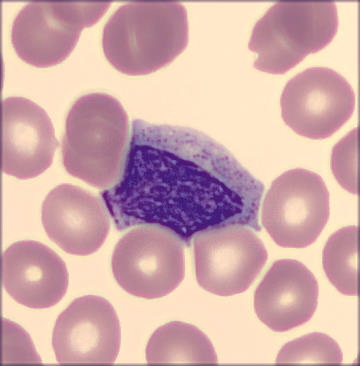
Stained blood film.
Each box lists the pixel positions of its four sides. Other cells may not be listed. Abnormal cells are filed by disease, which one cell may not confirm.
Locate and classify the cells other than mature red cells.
Myelocyte: left=100, top=121, right=262, bottom=247